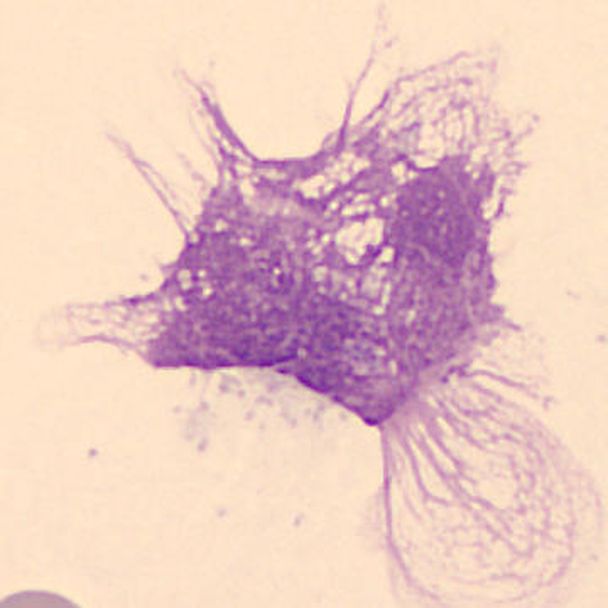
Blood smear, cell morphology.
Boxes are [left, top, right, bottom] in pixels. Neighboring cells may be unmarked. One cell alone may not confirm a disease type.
Lysed cell: [99, 113, 503, 477]